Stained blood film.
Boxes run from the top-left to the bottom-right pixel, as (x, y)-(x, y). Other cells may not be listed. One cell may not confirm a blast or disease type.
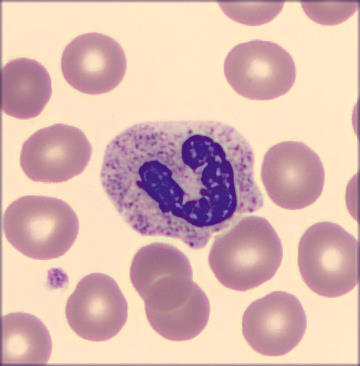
(99, 114)-(257, 249): neutrophil